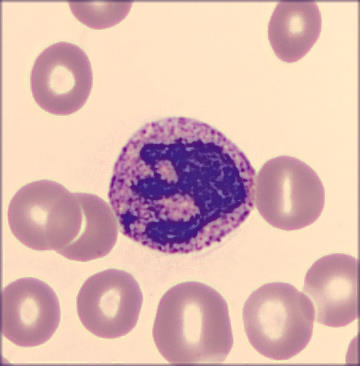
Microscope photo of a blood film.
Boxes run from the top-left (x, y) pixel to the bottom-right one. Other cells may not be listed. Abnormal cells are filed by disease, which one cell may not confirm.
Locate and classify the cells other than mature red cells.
Basophil: (106, 115) to (256, 258)